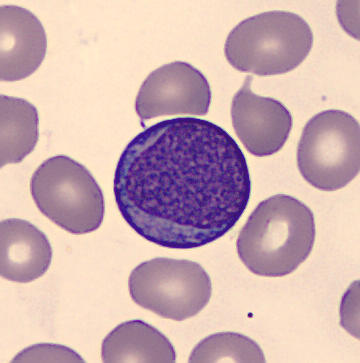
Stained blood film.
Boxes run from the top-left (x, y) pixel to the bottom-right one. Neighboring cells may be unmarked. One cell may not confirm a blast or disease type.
Myeloblast: (111, 116) to (252, 251)